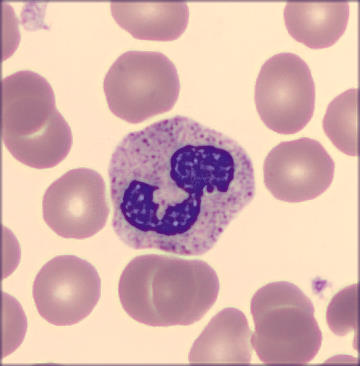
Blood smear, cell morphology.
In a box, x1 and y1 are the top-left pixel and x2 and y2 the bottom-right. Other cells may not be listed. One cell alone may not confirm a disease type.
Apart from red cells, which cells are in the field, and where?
Neutrophil: x1=107 y1=114 x2=255 y2=259